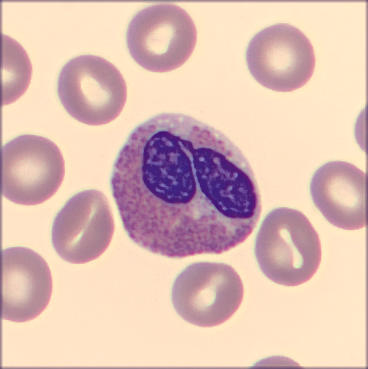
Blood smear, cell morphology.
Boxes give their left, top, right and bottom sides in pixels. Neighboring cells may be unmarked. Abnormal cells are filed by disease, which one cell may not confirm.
Eosinophil: left=108, top=111, right=262, bottom=260